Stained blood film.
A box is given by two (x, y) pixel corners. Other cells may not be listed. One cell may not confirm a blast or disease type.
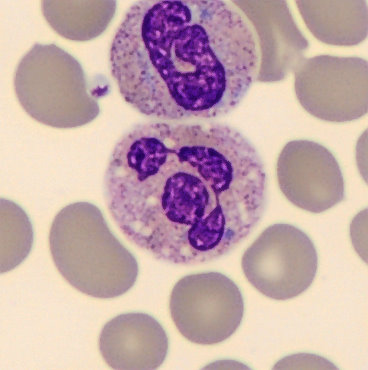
Neutrophil: (101, 117)-(267, 268)
Neutrophil: (108, 0)-(258, 125)